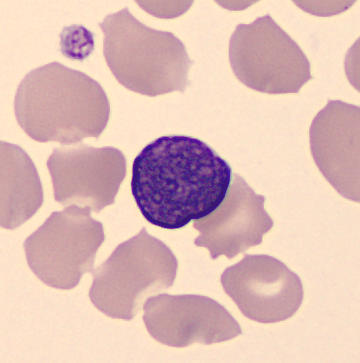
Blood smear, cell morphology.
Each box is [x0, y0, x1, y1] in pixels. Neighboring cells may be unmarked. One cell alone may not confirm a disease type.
[129, 131, 232, 230]: follicular lymphoma cell